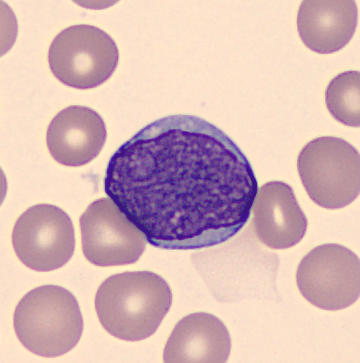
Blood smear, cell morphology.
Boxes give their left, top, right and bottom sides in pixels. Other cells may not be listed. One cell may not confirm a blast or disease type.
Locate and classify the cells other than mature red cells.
Lymphoblast: left=103, top=112, right=258, bottom=252